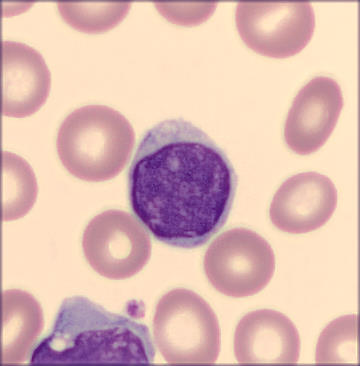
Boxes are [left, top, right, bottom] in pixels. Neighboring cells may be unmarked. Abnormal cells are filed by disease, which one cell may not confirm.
Blood smear, cell morphology.
[126, 117, 237, 249]: chronic lymphocytic leukemia cell